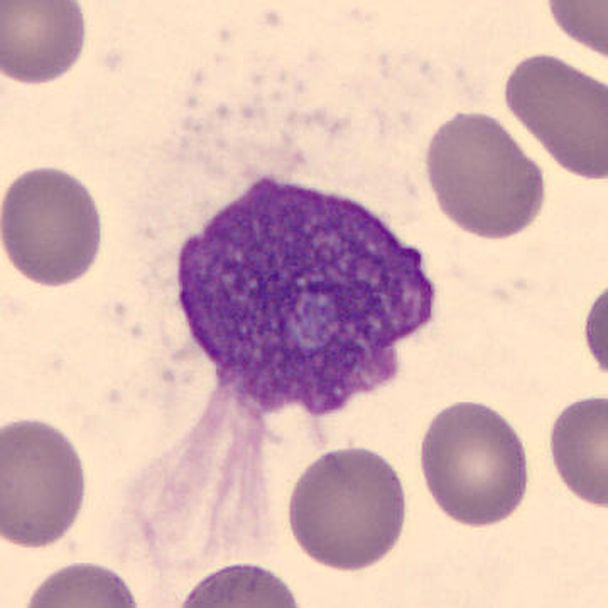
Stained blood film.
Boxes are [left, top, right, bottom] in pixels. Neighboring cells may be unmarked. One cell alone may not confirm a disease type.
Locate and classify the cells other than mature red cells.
Lysed cell: [173, 175, 434, 415]